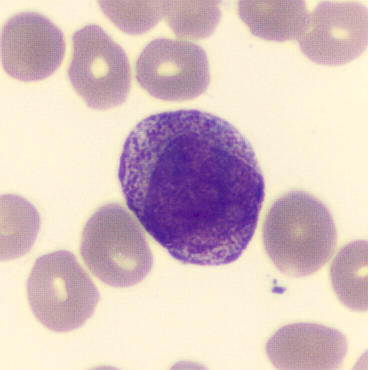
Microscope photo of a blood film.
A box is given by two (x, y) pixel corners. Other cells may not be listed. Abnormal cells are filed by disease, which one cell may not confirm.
Acute promyelocytic leukemia (AML-M3) cell: (116, 107)-(268, 268)